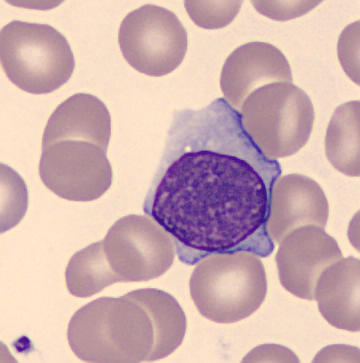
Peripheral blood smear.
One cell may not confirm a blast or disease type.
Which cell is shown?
The cell is a hyperbasophilic/activated lymphocyte.